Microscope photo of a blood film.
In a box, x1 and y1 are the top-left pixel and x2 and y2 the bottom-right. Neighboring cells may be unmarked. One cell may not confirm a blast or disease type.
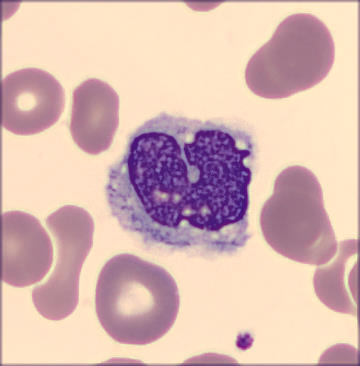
Monocyte: x1=103 y1=111 x2=257 y2=260